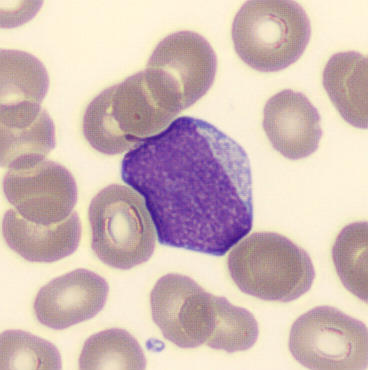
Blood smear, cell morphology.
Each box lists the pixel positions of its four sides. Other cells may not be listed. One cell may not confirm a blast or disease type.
left=120, top=113, right=258, bottom=260: myeloblast